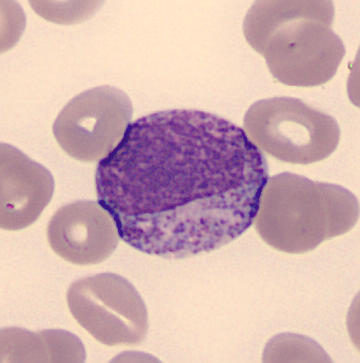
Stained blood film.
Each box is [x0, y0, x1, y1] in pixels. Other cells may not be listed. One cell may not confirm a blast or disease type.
Promyelocyte: [92, 104, 269, 262]